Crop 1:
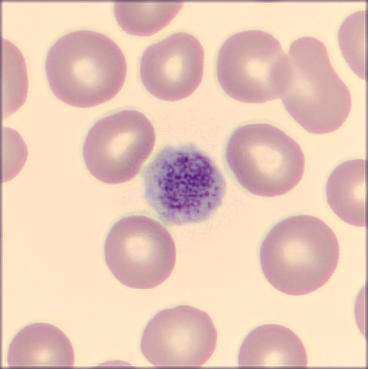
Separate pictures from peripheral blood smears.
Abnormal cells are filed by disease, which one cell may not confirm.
Giant platelet.
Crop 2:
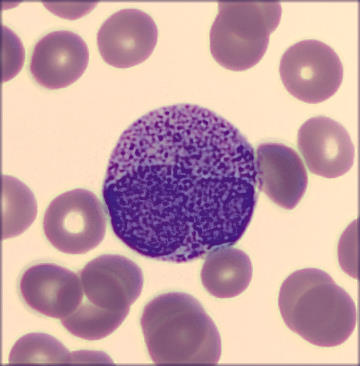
Promyelocyte.
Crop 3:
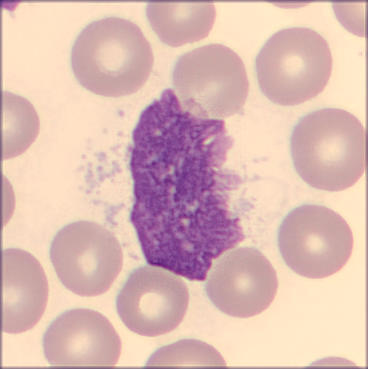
Lysed cell.